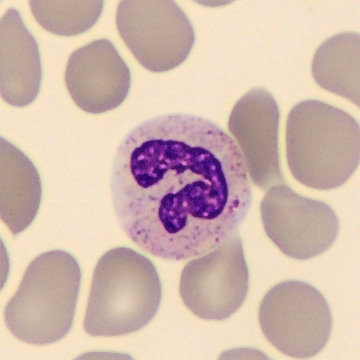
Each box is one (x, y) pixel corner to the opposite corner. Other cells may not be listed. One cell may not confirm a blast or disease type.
Stained blood film.
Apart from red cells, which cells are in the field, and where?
Neutrophil: (107, 112) to (252, 263)